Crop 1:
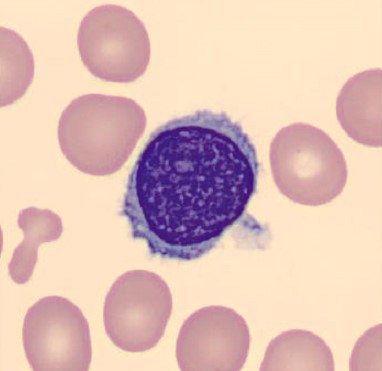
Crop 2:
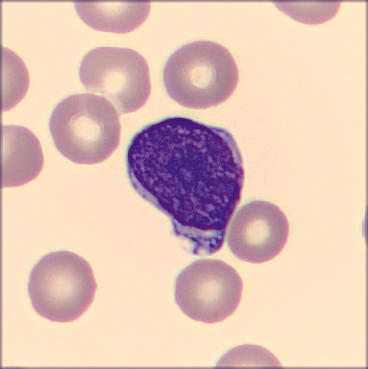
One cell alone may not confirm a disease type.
Stained blood films; one typed cell per picture, not always from one patient.
Crop 1: mantle cell lymphoma cell
Crop 2: lymphoblast